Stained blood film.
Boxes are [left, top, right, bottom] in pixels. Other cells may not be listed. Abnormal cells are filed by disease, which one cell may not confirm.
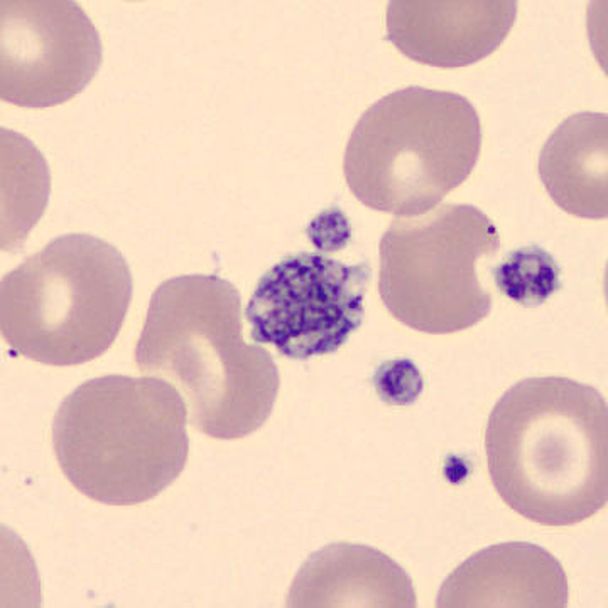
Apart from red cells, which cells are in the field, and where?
Giant platelet: [245, 251, 372, 360]